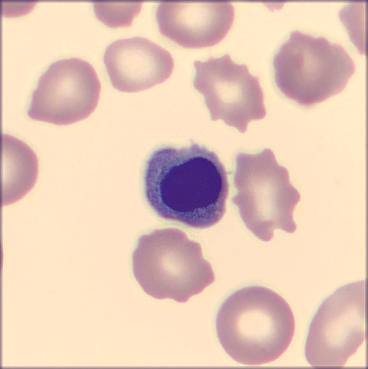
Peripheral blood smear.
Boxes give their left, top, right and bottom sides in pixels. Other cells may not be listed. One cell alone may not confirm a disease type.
Erythroblast: left=140, top=141, right=230, bottom=228